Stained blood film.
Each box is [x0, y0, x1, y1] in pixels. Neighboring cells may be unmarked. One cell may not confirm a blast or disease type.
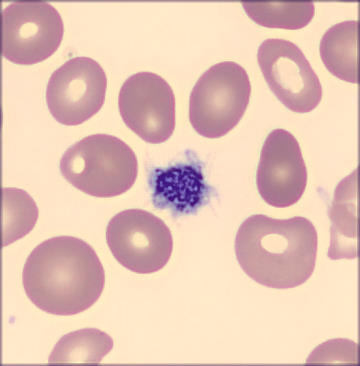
Giant platelet: [145, 153, 212, 216]